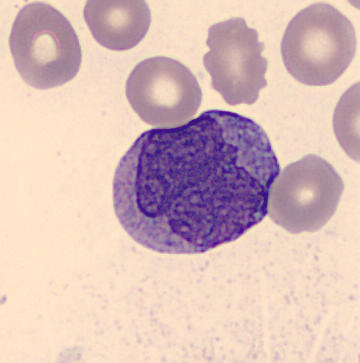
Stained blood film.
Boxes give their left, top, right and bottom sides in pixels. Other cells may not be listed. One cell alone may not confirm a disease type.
Acute promyelocytic leukemia (AML-M3) cell: left=111, top=106, right=279, bottom=255